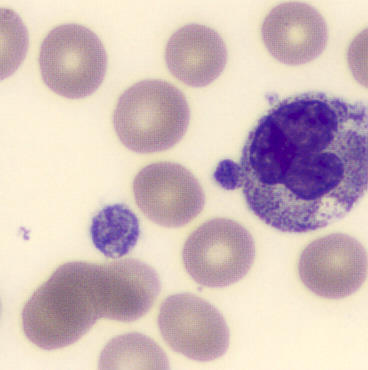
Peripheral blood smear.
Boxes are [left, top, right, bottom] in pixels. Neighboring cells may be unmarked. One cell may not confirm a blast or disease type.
Giant platelet: [67, 184, 199, 331]